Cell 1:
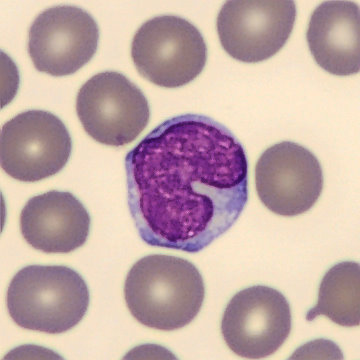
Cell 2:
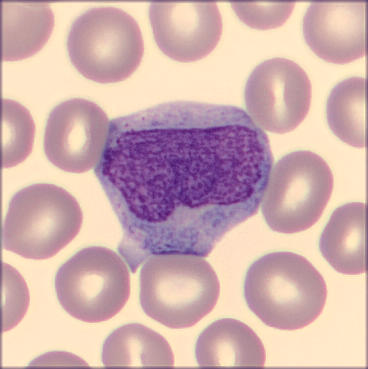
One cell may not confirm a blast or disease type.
Stained blood films; one typed cell per picture, not always from one patient.
Cell 1: follicular lymphoma cell
Cell 2: monocyte